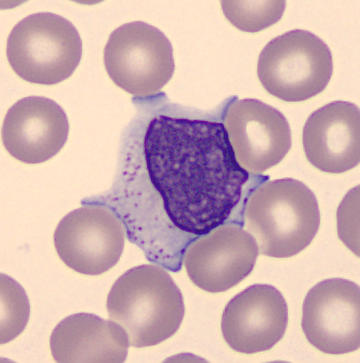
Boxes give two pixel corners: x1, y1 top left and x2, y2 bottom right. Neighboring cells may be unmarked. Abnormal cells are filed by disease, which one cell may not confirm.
Stained blood film.
Large granular lymphocyte: x1=106 y1=98 x2=246 y2=273